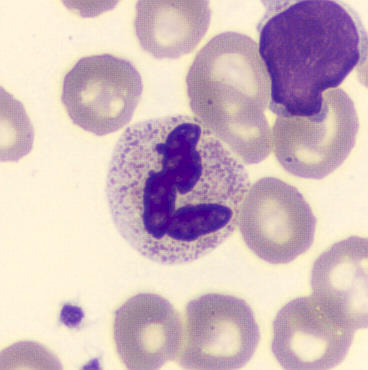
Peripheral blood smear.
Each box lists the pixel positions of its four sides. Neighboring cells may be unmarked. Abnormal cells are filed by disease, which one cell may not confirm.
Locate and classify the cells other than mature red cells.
Neutrophil: left=102, top=113, right=250, bottom=267